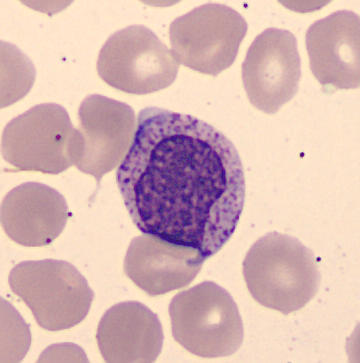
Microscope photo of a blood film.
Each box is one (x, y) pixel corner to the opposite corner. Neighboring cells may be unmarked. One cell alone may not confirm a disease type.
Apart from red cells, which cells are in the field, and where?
Myelocyte: (116, 106) to (247, 264)